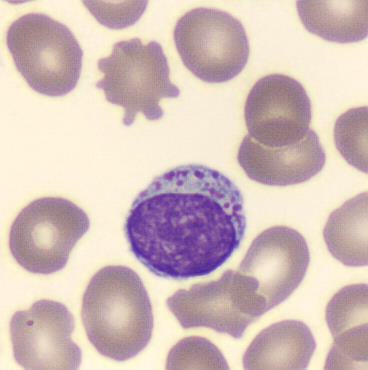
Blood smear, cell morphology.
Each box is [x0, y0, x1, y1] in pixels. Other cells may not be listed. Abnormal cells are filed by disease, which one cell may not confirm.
Large granular lymphocyte: [123, 160, 249, 283]